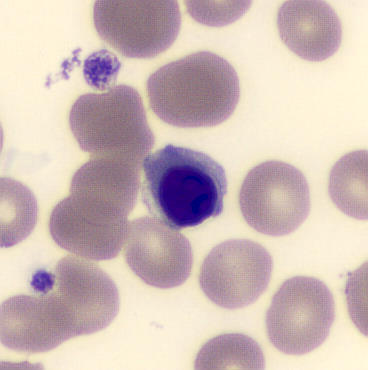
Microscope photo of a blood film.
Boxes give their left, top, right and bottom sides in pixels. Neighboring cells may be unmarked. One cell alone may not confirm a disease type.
left=140, top=143, right=230, bottom=228: erythroblast